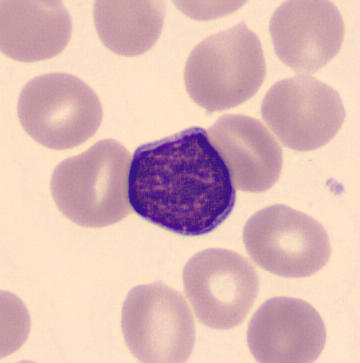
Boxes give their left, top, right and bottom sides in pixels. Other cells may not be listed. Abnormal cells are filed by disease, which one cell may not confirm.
Microscope photo of a blood film.
Chronic lymphocytic leukemia cell: left=126, top=125, right=236, bottom=237